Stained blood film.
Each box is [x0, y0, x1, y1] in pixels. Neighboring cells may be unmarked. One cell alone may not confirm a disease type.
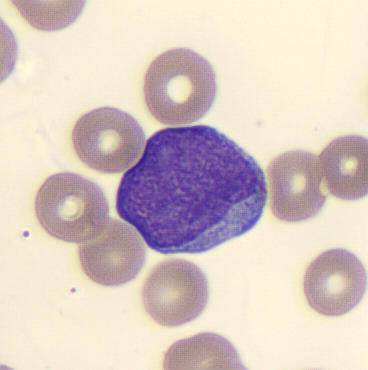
Myeloblast: [112, 120, 272, 259]